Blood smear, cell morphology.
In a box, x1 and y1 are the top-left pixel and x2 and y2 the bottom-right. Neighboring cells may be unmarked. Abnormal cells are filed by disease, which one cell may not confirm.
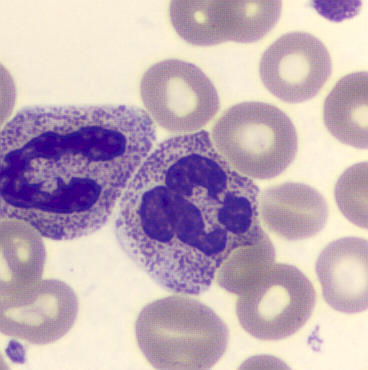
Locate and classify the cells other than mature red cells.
Neutrophil: x1=0 y1=100 x2=159 y2=243
Neutrophil: x1=113 y1=130 x2=267 y2=297